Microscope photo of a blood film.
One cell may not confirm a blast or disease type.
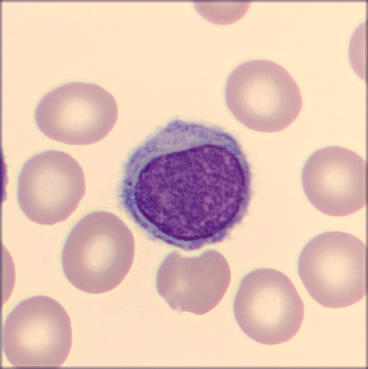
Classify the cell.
This is a marginal zone lymphoma cell.